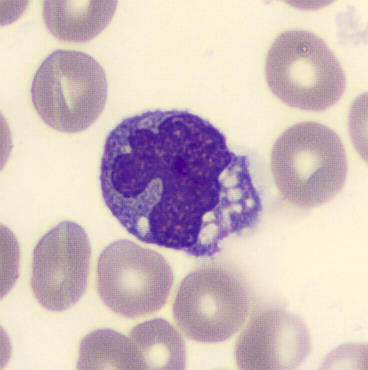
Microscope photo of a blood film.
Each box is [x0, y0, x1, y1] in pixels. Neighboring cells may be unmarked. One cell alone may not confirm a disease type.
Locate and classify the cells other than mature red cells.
Monocyte: [96, 102, 262, 259]